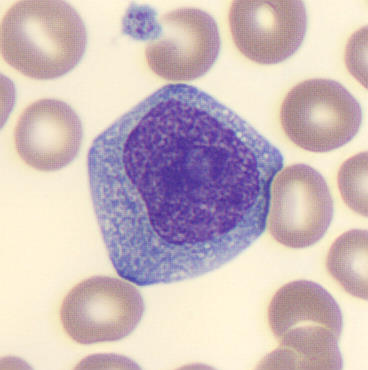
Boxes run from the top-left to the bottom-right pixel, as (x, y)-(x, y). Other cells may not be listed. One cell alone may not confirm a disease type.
Blood smear, cell morphology.
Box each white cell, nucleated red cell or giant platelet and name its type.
Monoblast: (82, 76)-(286, 287)